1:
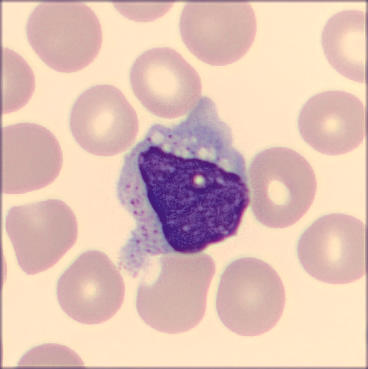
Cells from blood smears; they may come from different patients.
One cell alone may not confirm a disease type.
Large granular lymphocyte.
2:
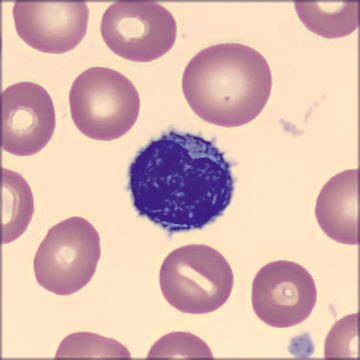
Chronic lymphocytic leukemia cell.
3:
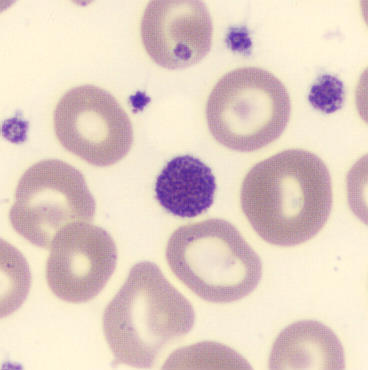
Giant platelet.
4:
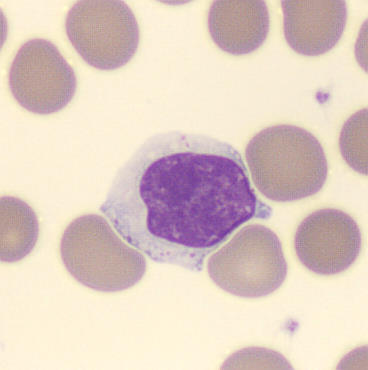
Large granular lymphocyte.